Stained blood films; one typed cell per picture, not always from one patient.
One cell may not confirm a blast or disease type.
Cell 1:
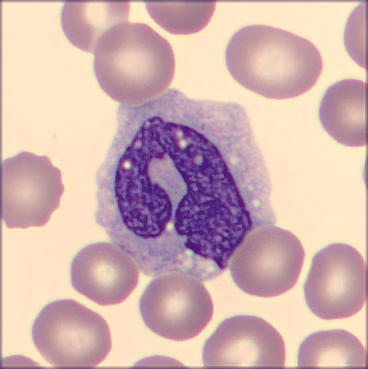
Monocyte.
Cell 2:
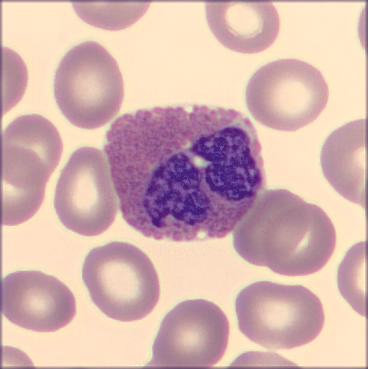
Eosinophil.